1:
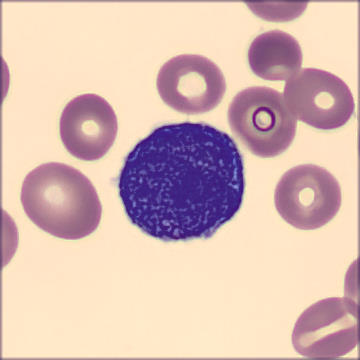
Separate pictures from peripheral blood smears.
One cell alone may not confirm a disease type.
Acute promyelocytic leukemia (AML-M3) cell.
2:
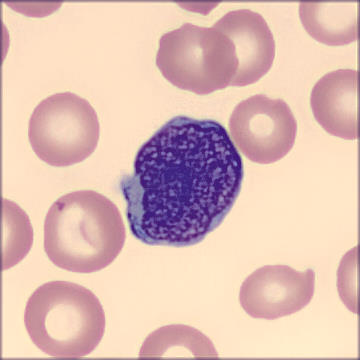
Undifferentiated blast.
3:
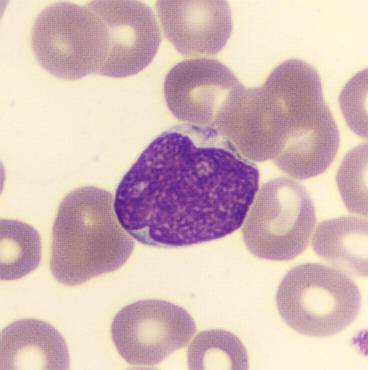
Undifferentiated blast.
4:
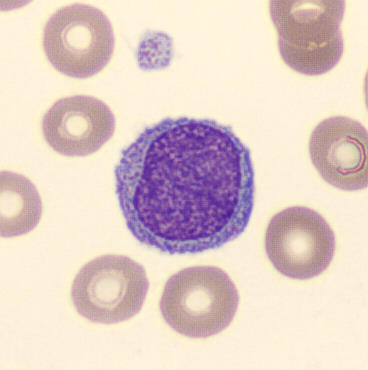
Monoblast.
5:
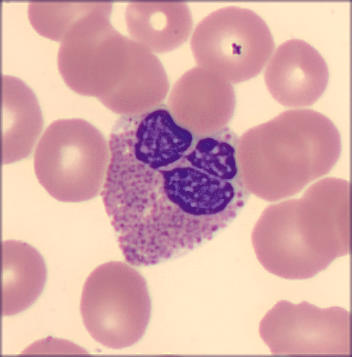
Eosinophil.
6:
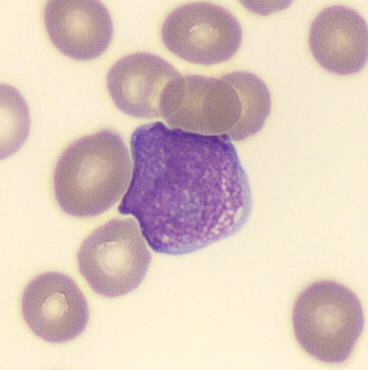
Undifferentiated blast.